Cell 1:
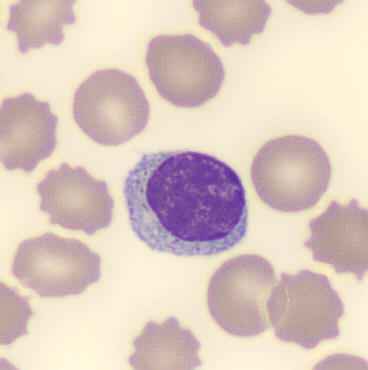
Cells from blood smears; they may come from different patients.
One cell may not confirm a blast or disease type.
Large granular lymphocyte.
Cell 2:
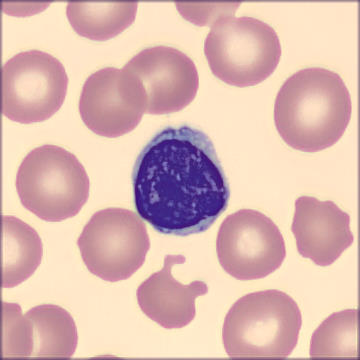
Chronic lymphocytic leukemia cell.
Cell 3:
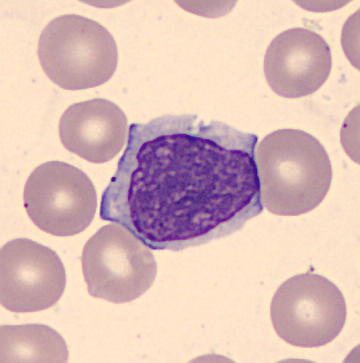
Hyperbasophilic/activated lymphocyte.
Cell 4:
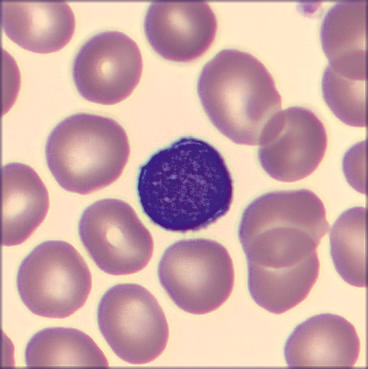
Lymphocyte.